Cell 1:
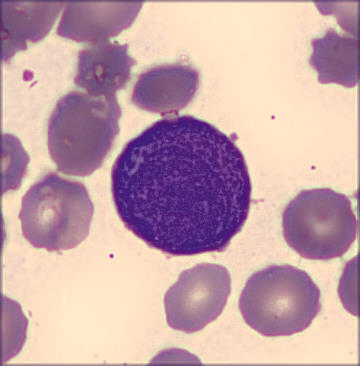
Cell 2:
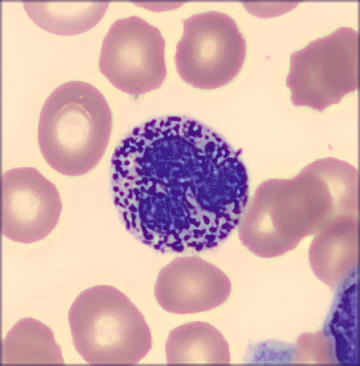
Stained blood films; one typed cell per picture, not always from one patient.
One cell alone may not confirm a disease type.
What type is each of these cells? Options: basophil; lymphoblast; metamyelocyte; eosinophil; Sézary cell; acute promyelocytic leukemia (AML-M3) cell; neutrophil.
Cell 1: acute promyelocytic leukemia (AML-M3) cell
Cell 2: basophil